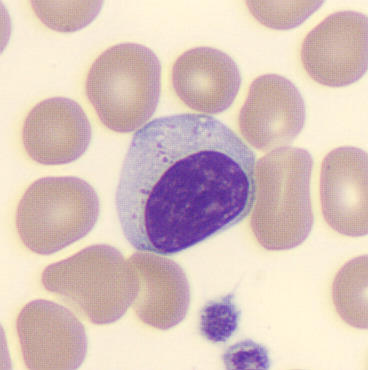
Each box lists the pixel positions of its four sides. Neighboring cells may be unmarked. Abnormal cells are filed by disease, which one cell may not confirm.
Blood smear, cell morphology.
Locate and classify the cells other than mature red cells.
Large granular lymphocyte: left=114, top=109, right=257, bottom=257